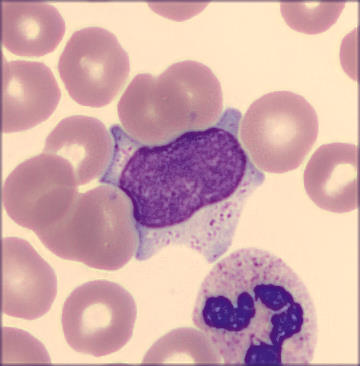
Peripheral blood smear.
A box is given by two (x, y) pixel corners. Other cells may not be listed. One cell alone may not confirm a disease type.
Large granular lymphocyte: (111, 111)-(264, 265)
Neutrophil: (193, 244)-(319, 366)